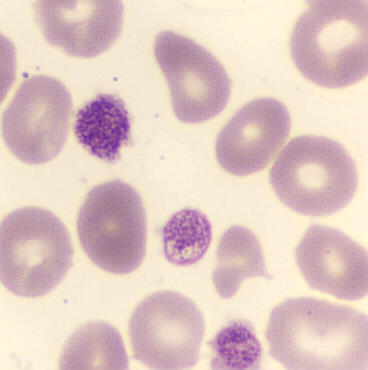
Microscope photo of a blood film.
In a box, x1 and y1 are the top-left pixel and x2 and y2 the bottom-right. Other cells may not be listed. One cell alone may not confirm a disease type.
Giant platelet: x1=72 y1=91 x2=134 y2=164